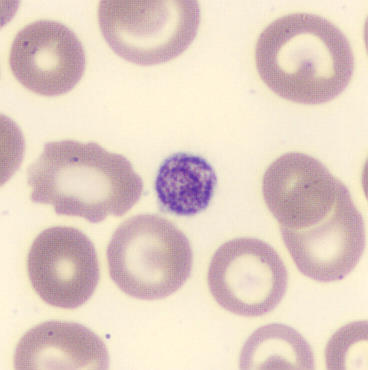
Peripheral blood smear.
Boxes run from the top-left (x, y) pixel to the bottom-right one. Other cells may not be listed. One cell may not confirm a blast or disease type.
Giant platelet: (144, 142) to (219, 226)